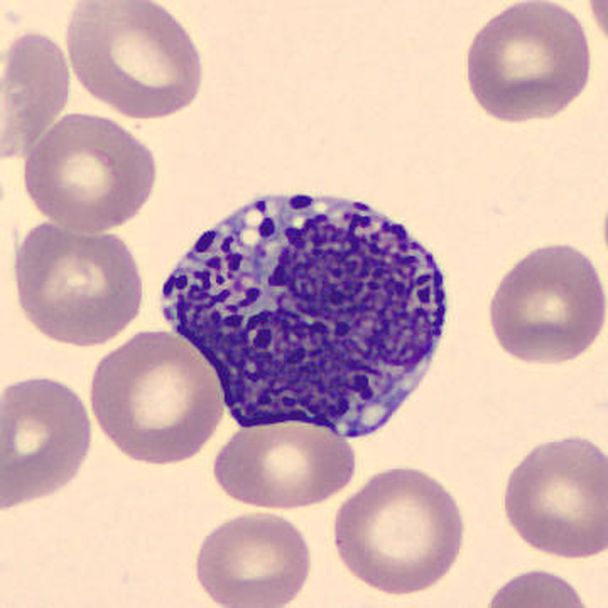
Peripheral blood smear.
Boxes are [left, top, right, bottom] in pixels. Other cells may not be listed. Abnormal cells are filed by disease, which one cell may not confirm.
Basophil: [147, 189, 467, 441]